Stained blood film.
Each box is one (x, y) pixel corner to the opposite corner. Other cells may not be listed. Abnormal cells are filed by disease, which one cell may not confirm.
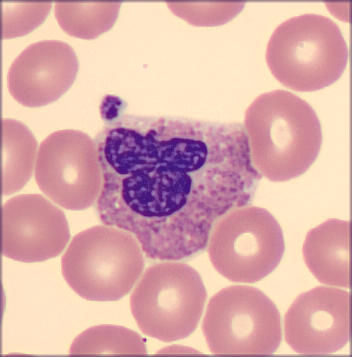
(93, 111) to (258, 261): eosinophil